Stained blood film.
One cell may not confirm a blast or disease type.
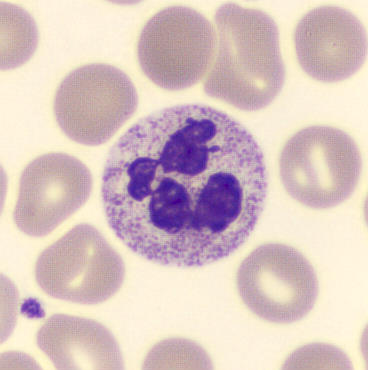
This is a neutrophil.